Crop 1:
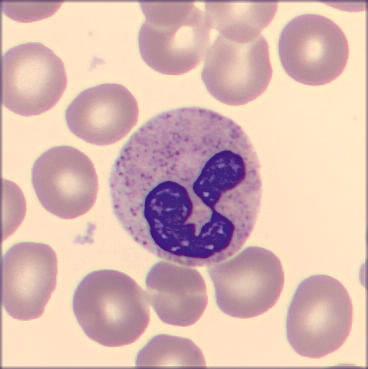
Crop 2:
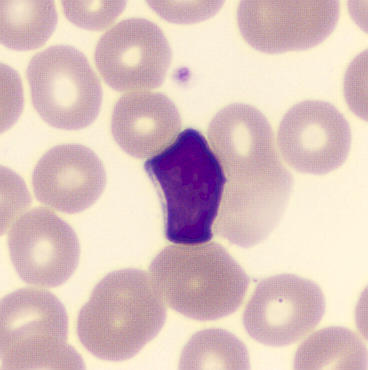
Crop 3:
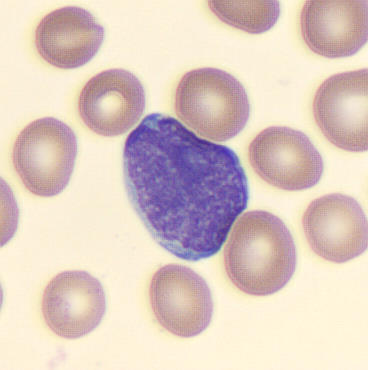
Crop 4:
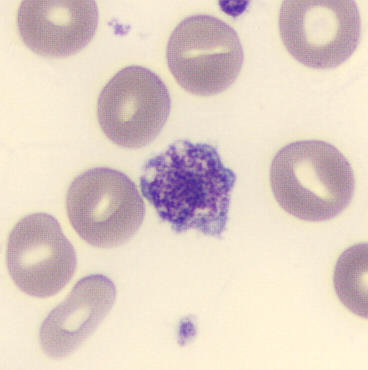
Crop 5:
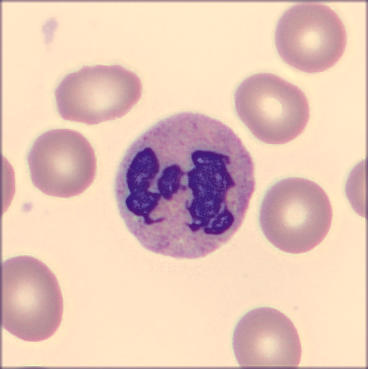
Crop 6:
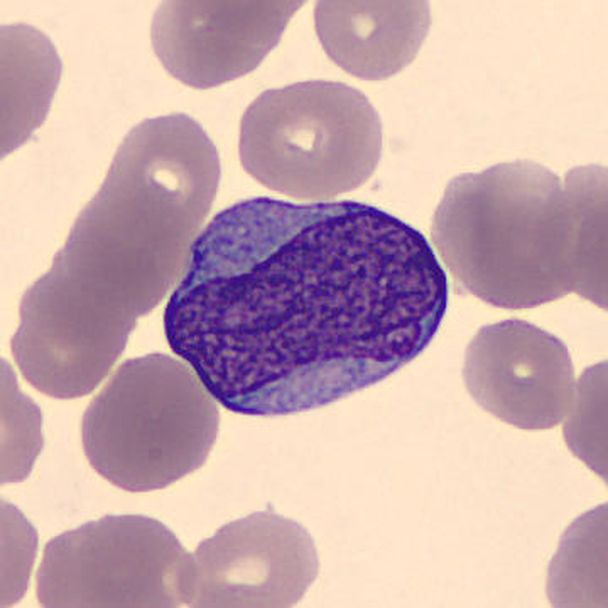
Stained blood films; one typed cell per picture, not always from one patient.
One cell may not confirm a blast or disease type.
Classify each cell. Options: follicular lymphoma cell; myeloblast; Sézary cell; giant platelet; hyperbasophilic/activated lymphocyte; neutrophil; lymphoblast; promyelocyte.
Crop 1: neutrophil
Crop 2: follicular lymphoma cell
Crop 3: lymphoblast
Crop 4: giant platelet
Crop 5: neutrophil
Crop 6: myeloblast